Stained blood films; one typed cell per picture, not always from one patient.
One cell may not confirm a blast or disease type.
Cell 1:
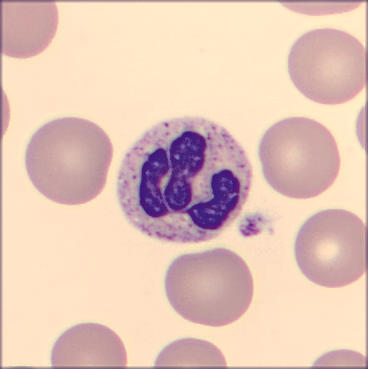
Neutrophil.
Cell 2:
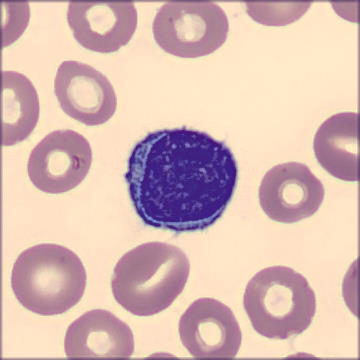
Lymphocyte.
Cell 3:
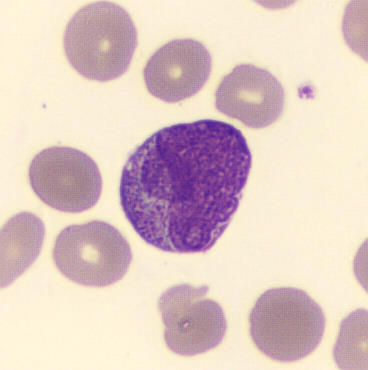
Acute promyelocytic leukemia (AML-M3) cell.
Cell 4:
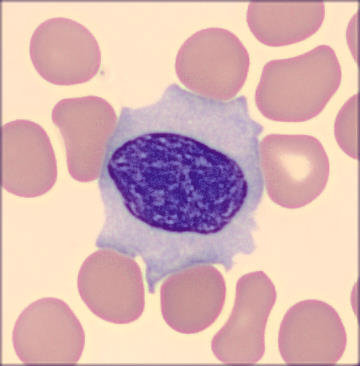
Marginal zone lymphoma cell.
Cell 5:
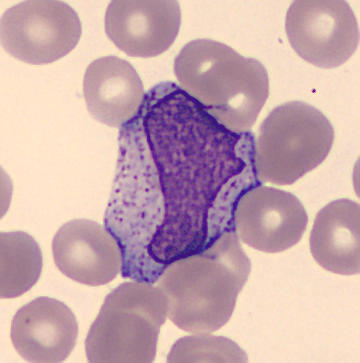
Myelocyte.
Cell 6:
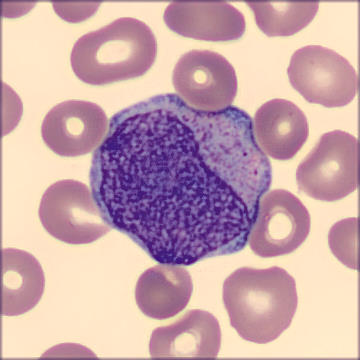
Acute promyelocytic leukemia (AML-M3) cell.